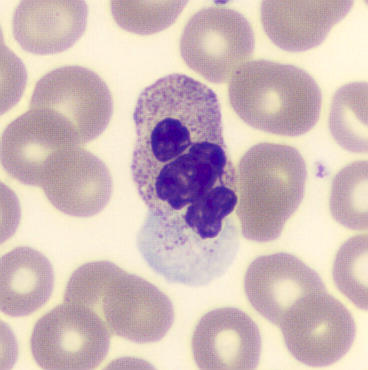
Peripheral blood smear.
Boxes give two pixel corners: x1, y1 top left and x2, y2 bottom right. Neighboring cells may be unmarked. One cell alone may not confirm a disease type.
Neutrophil: x1=129 y1=68 x2=240 y2=289